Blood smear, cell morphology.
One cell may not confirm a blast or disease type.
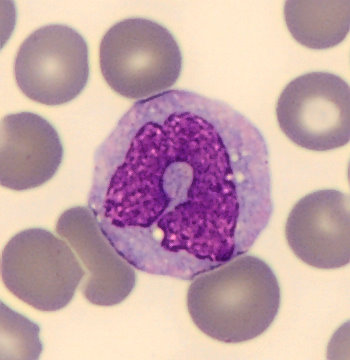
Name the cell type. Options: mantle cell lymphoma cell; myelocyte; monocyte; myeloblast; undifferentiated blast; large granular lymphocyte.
The cell is a monocyte.